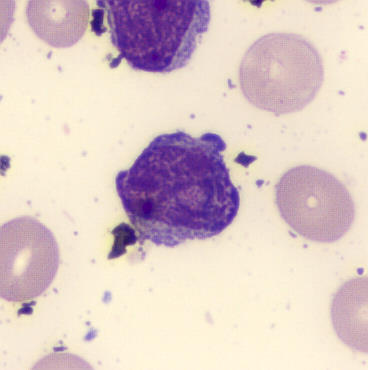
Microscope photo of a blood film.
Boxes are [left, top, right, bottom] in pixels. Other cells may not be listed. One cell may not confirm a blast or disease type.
Lymphoblast: [114, 126, 242, 249]